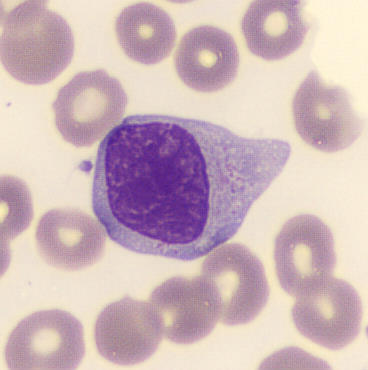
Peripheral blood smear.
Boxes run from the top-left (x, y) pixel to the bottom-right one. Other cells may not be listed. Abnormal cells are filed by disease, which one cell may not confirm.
(87, 111) to (293, 262): hyperbasophilic/activated lymphocyte